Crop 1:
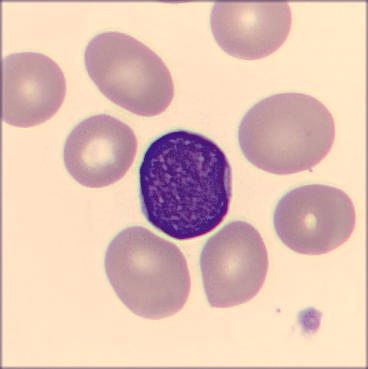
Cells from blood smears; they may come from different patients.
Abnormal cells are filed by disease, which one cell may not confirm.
Lymphoblast.
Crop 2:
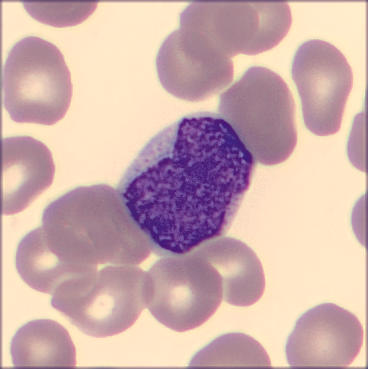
Myeloblast.
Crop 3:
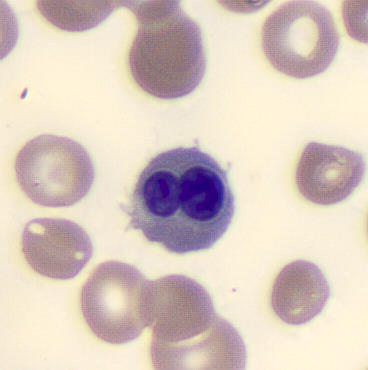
Erythroblast.
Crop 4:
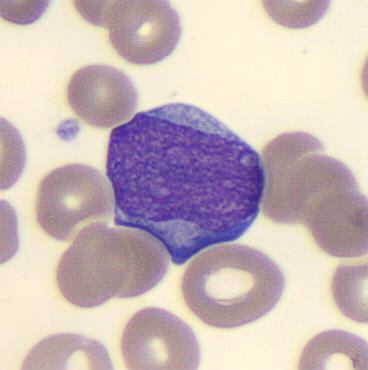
Myeloblast.